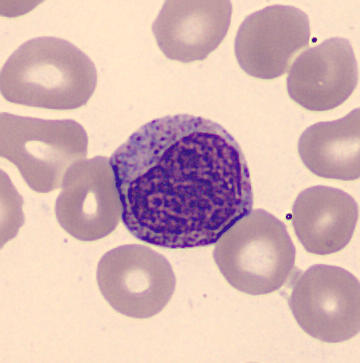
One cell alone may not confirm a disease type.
Peripheral blood smear.
Classified as a myelocyte.